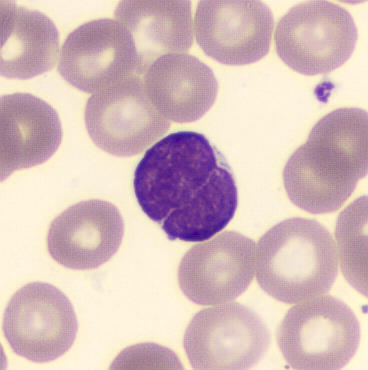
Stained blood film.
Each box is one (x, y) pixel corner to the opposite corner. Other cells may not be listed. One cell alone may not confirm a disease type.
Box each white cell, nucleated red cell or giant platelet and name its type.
Follicular lymphoma cell: (132, 127) to (240, 243)